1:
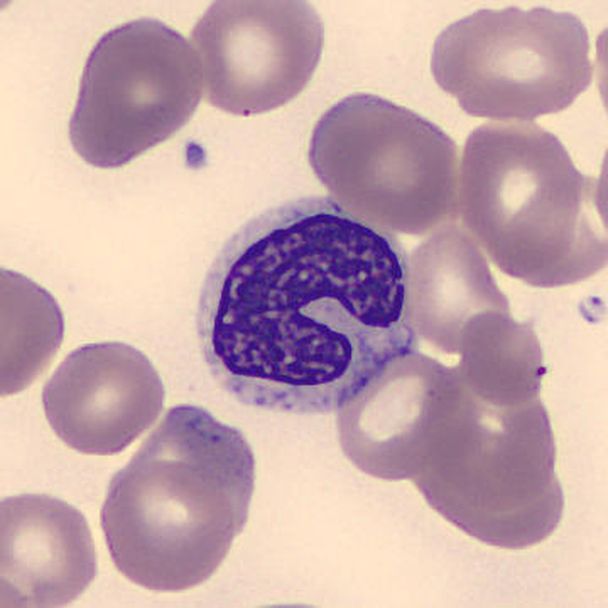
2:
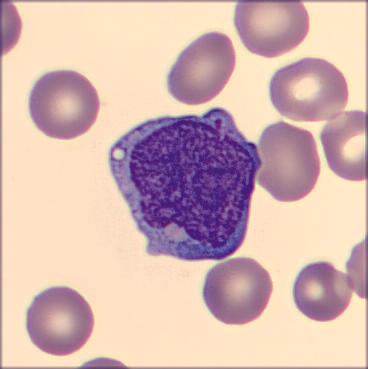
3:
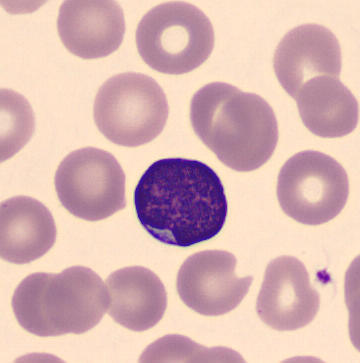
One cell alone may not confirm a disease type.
Stained blood films; one typed cell per picture, not always from one patient.
1: metamyelocyte
2: lymphoblast
3: chronic lymphocytic leukemia cell